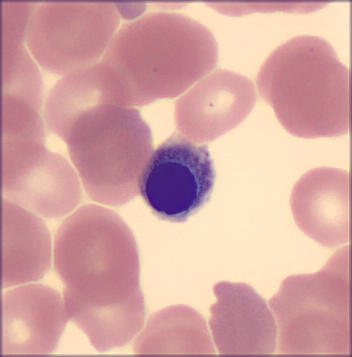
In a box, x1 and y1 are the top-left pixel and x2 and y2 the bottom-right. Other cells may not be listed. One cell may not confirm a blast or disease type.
Peripheral blood smear.
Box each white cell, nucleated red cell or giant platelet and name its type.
Erythroblast: x1=138 y1=139 x2=217 y2=222